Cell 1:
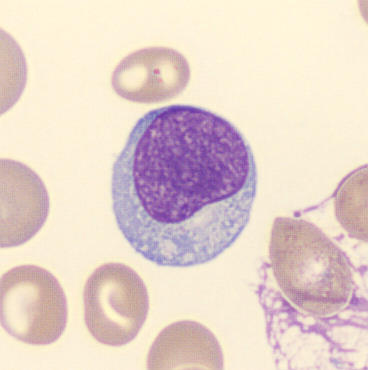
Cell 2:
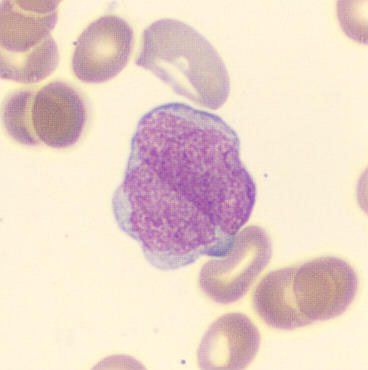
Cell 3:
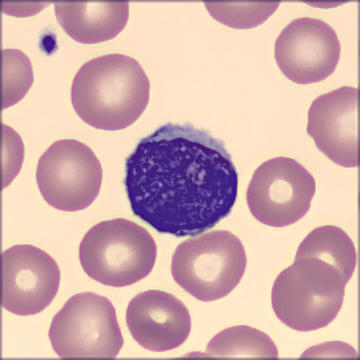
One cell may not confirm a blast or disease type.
Cells from blood smears; they may come from different patients.
Cell 1: hyperbasophilic/activated lymphocyte
Cell 2: acute promyelocytic leukemia (AML-M3) cell
Cell 3: chronic lymphocytic leukemia cell